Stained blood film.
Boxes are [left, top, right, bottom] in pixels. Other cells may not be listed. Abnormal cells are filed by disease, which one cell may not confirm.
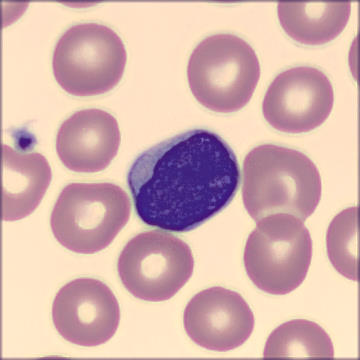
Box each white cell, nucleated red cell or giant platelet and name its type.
Chronic lymphocytic leukemia cell: [126, 125, 240, 233]